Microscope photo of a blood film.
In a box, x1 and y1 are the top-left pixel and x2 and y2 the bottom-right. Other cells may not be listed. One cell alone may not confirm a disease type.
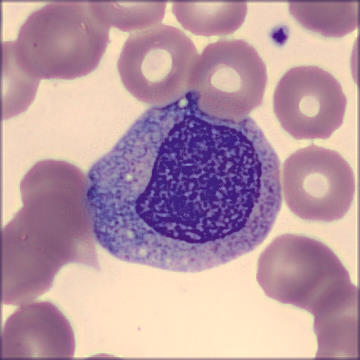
x1=85 y1=90 x2=285 y2=274: promyelocyte